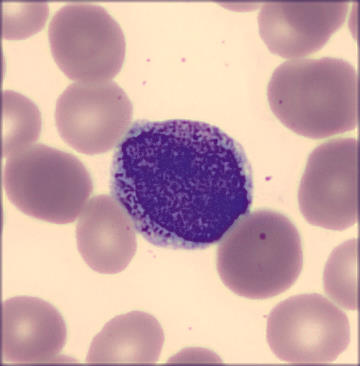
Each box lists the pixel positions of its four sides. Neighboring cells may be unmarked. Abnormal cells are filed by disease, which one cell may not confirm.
Stained blood film.
Acute promyelocytic leukemia (AML-M3) cell: left=109, top=116, right=254, bottom=252